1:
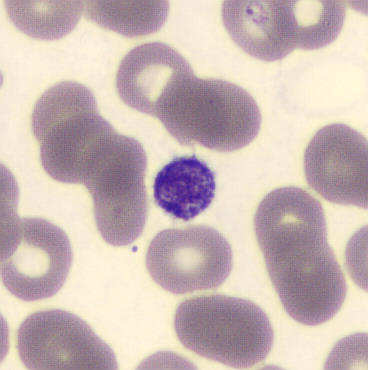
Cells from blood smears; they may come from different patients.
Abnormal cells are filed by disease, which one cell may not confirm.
Giant platelet.
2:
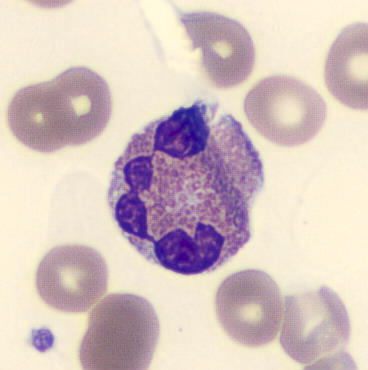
Eosinophil.
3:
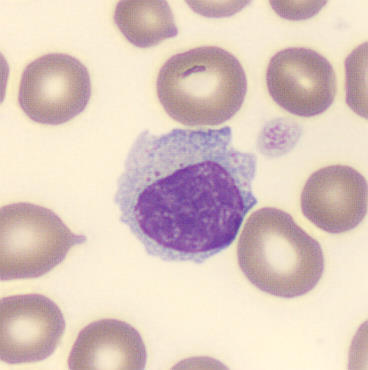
Large granular lymphocyte.
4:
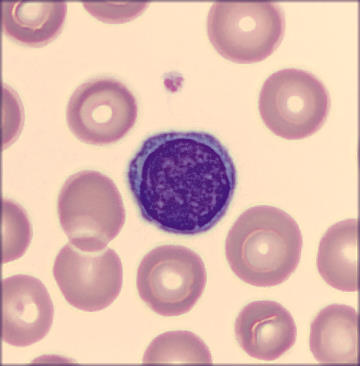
Lymphocyte.
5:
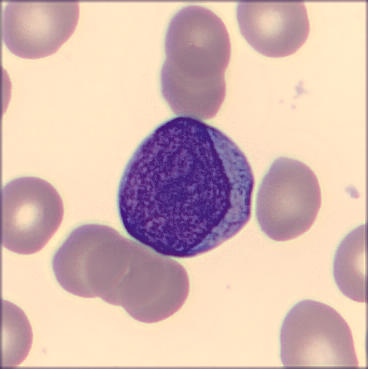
Myeloblast.
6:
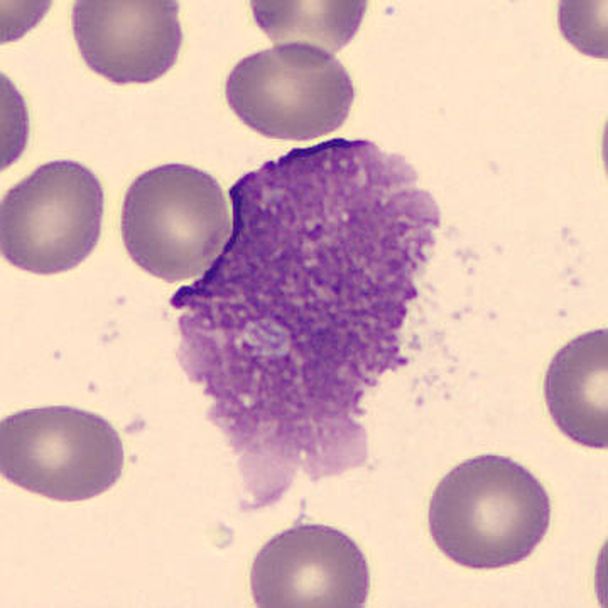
Lysed cell.